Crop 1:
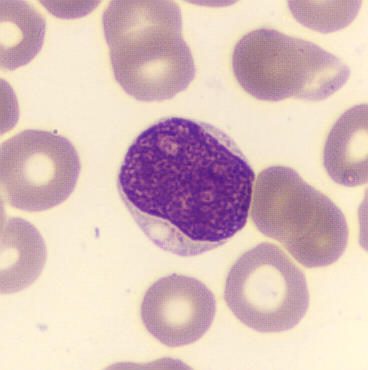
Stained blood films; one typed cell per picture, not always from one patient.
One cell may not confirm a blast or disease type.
Myeloblast or monoblast (labeled differently on repeated readings).
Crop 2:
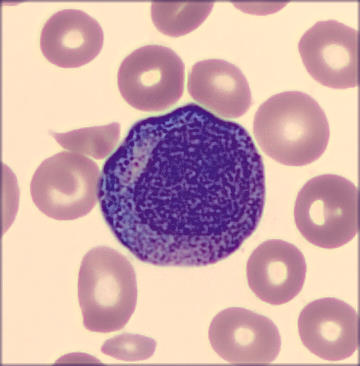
Promyelocyte.
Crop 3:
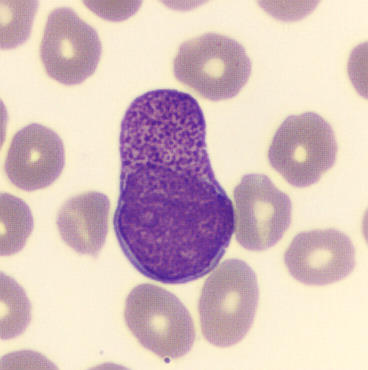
Acute promyelocytic leukemia (AML-M3) cell.
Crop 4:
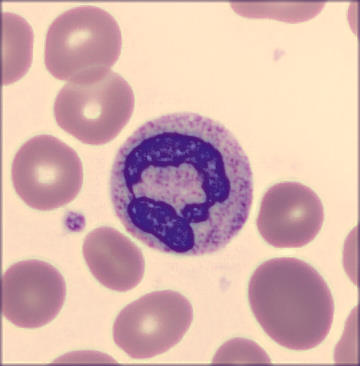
Neutrophil.